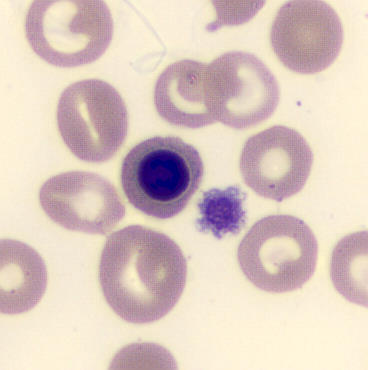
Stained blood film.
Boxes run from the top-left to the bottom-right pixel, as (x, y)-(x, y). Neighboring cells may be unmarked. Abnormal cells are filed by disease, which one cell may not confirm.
Erythroblast: (118, 134)-(206, 219)